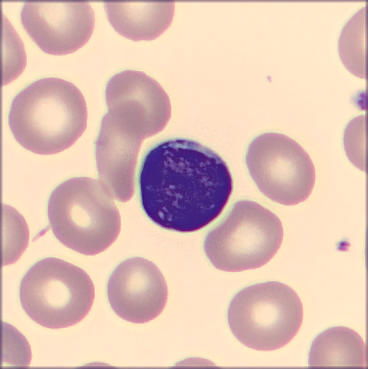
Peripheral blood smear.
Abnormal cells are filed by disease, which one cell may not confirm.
Chronic lymphocytic leukemia cell.